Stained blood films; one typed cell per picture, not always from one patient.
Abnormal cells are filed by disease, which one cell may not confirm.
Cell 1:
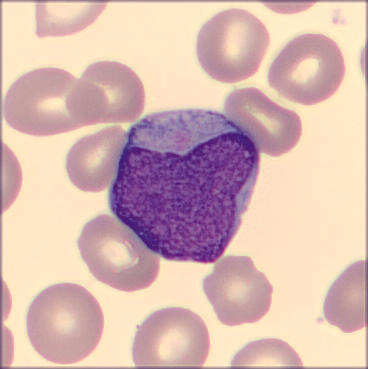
Myeloblast.
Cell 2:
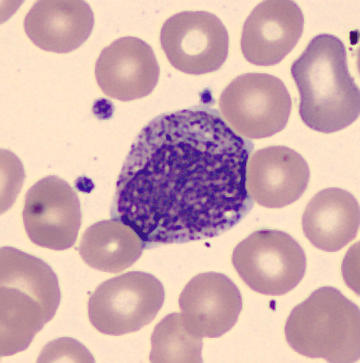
Metamyelocyte.
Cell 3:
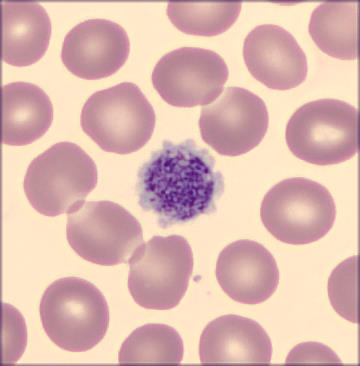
Giant platelet.